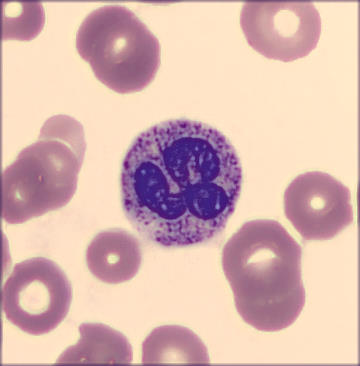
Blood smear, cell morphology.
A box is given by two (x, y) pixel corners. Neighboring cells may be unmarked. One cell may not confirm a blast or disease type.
Neutrophil: (117, 116)-(244, 249)